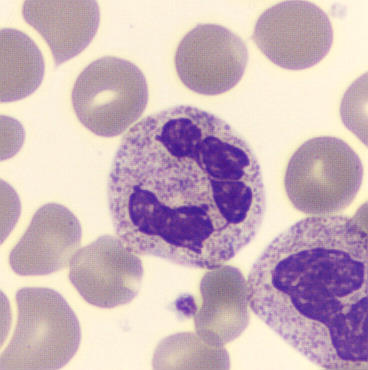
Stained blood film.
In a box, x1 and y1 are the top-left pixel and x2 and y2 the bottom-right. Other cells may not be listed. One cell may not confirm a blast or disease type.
x1=103 y1=107 x2=265 y2=269: neutrophil
x1=270 y1=227 x2=368 y2=370: neutrophil